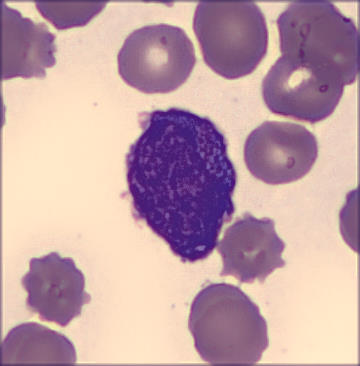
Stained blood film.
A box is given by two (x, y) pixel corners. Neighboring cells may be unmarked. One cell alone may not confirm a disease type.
(123, 107)-(237, 262): acute promyelocytic leukemia (AML-M3) cell